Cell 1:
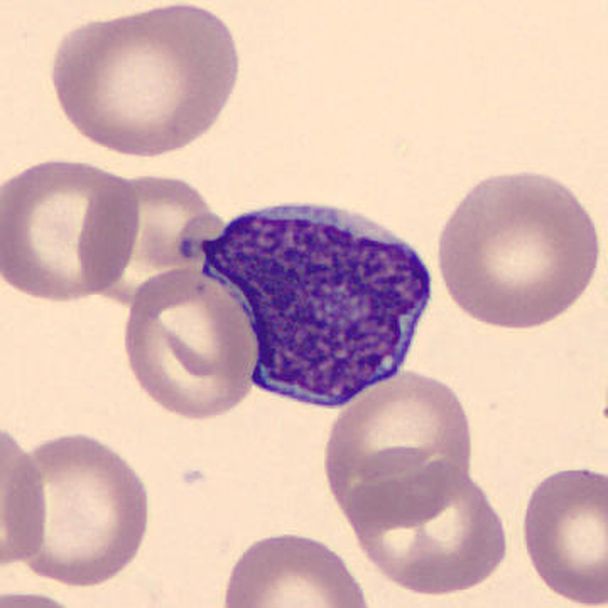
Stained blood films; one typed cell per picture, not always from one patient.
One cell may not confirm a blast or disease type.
Myeloblast.
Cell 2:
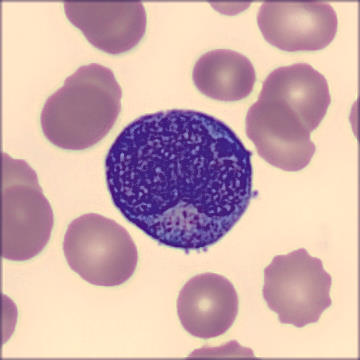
Acute promyelocytic leukemia (AML-M3) cell.
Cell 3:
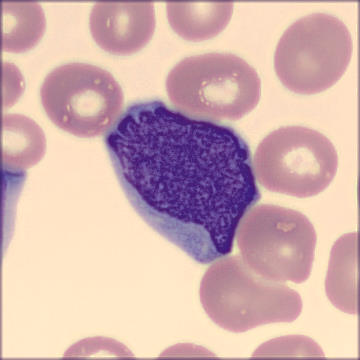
Undifferentiated blast.
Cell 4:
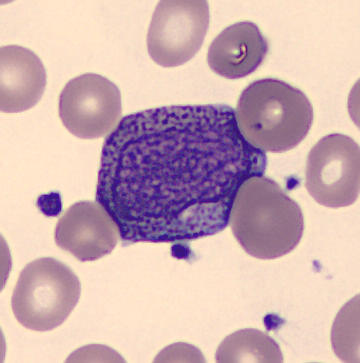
Promyelocyte.
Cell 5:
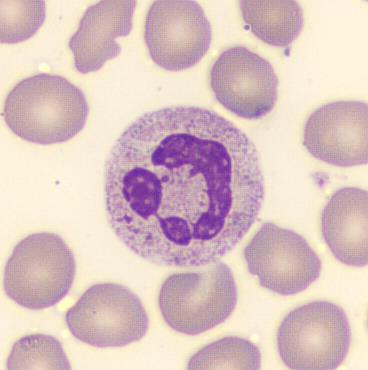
Neutrophil.
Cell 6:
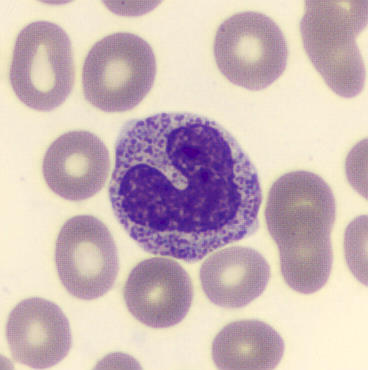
Metamyelocyte.
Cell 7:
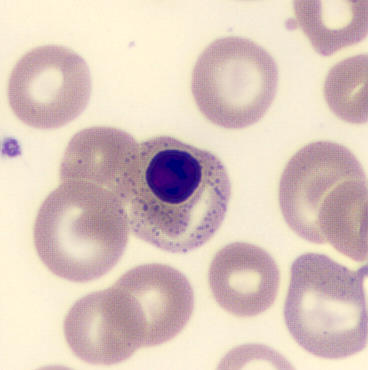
Erythroblast.
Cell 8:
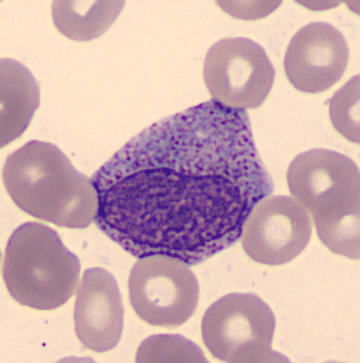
Promyelocyte.